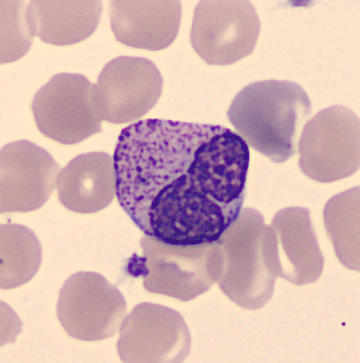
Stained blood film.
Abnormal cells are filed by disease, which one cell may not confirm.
Cell type: metamyelocyte.